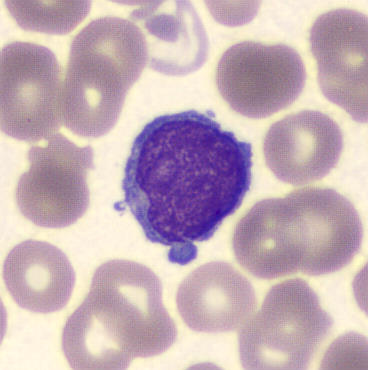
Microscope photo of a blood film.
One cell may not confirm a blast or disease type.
The cell is an undifferentiated blast.